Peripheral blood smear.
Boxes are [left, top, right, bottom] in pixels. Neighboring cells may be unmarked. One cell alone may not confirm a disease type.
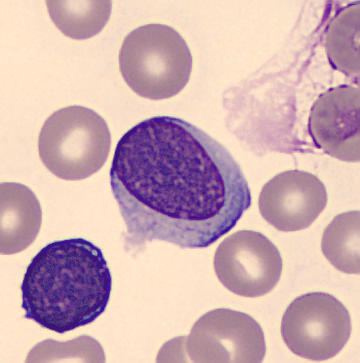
Lymphocyte: [19, 205, 109, 328]
Hyperbasophilic/activated lymphocyte: [106, 114, 250, 252]